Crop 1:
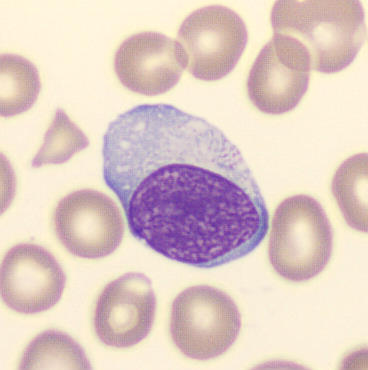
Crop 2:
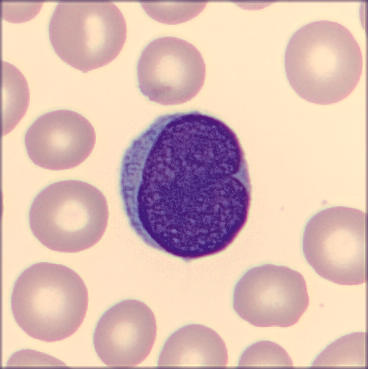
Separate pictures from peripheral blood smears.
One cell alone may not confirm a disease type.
Crop 1: hyperbasophilic/activated lymphocyte
Crop 2: Sézary cell